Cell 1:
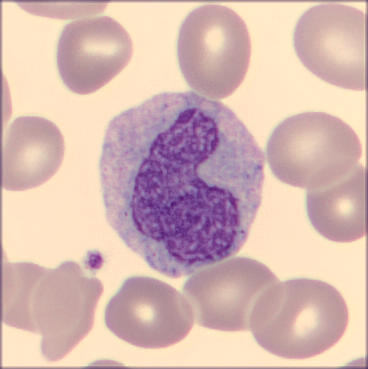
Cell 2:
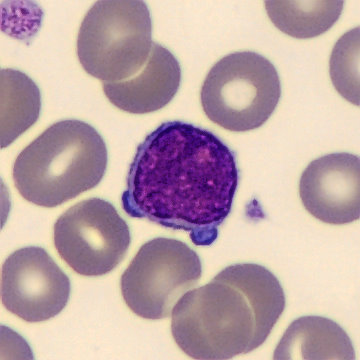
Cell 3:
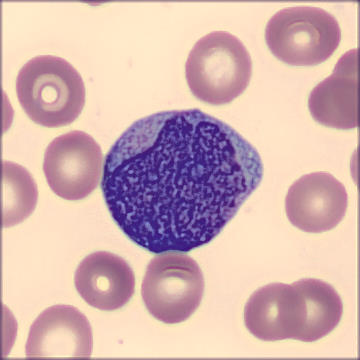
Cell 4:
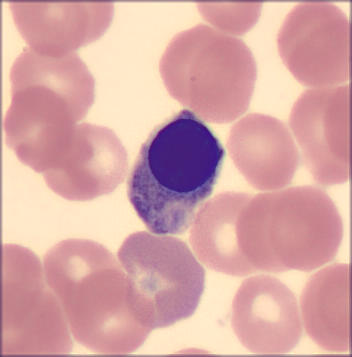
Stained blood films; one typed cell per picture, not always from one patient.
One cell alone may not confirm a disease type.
Cell 1: monocyte
Cell 2: lymphocyte
Cell 3: acute promyelocytic leukemia (AML-M3) cell
Cell 4: erythroblast